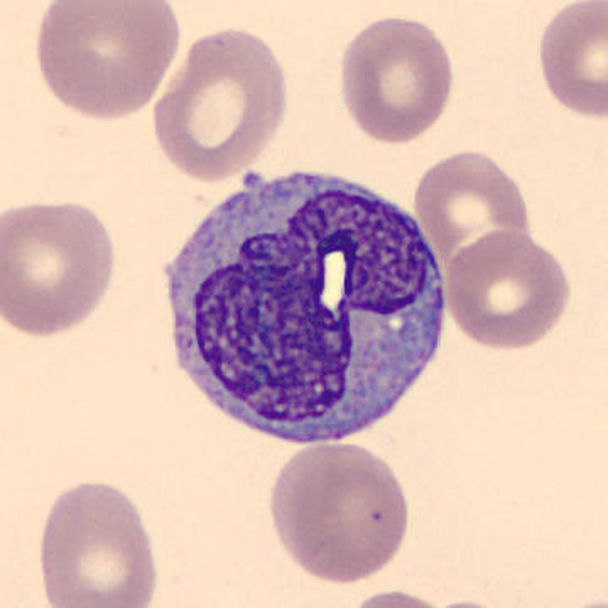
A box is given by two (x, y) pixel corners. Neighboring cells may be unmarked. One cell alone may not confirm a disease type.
Microscope photo of a blood film.
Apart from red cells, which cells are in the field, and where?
Monoblast: (162, 168)-(451, 446)